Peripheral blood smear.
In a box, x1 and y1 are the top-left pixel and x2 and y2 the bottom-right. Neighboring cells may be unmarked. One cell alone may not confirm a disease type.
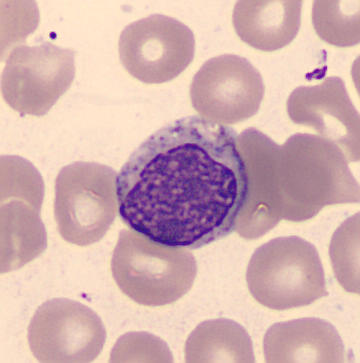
Myelocyte: x1=113 y1=115 x2=250 y2=252